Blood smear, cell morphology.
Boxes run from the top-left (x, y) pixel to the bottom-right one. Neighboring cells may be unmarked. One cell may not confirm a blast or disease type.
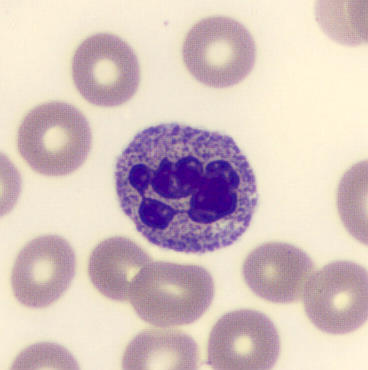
(111, 118) to (262, 259): neutrophil